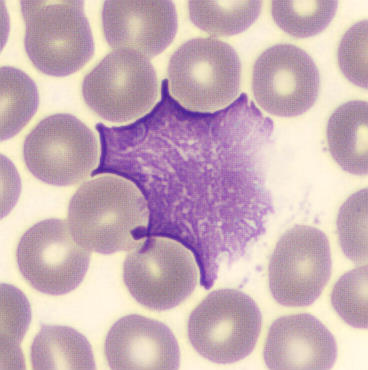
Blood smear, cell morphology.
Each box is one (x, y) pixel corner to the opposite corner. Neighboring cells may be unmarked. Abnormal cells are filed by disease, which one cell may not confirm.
(101, 91) to (273, 288): lysed cell